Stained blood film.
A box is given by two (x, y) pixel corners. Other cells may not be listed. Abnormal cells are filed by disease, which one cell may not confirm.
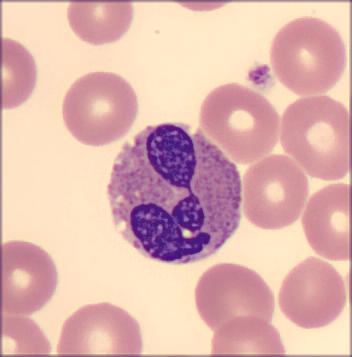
Eosinophil: (104, 120)-(242, 266)